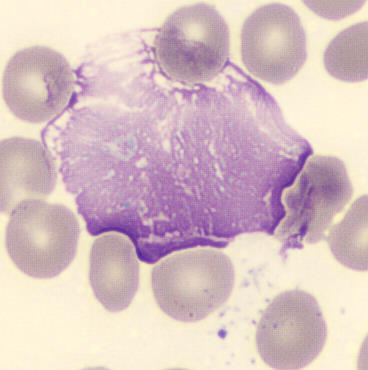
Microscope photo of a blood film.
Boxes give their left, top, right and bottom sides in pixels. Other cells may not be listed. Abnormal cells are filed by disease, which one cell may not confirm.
left=47, top=43, right=337, bottom=265: lysed cell